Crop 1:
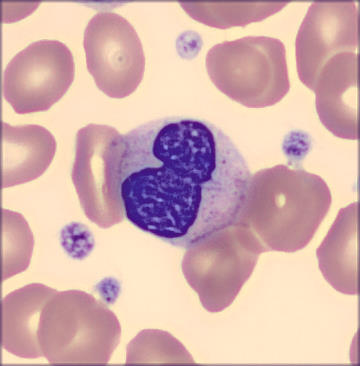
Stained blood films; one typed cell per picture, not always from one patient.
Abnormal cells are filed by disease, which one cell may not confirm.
Metamyelocyte.
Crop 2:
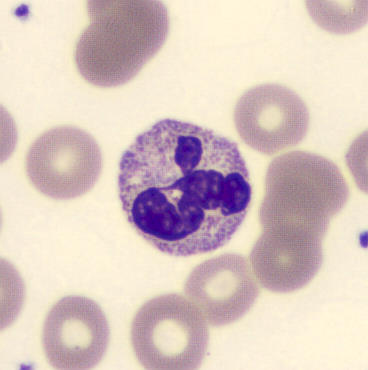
Neutrophil.
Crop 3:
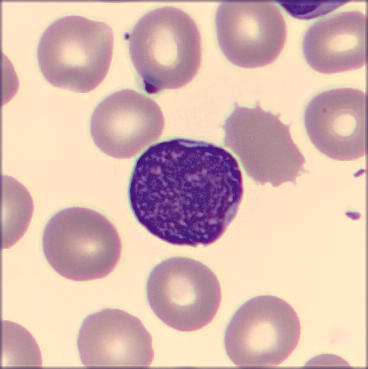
Lymphoblast.